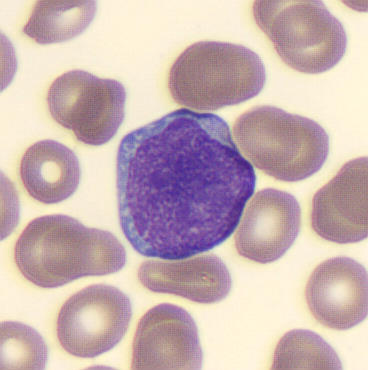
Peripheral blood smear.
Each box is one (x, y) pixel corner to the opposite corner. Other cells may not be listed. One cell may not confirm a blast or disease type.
Myeloblast: (111, 103) to (258, 261)